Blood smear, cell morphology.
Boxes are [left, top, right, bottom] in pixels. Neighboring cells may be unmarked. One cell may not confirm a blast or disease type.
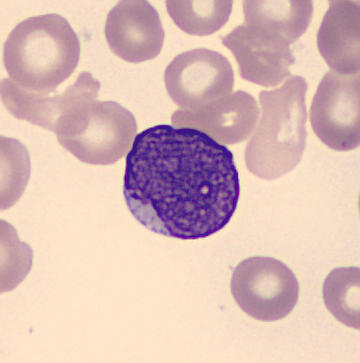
[121, 112, 241, 240]: lymphoblast